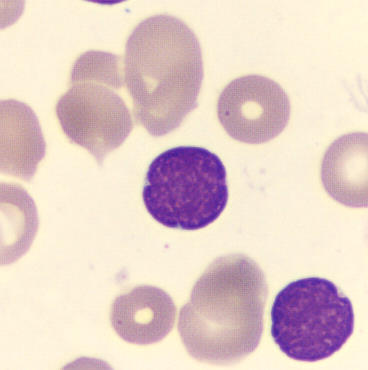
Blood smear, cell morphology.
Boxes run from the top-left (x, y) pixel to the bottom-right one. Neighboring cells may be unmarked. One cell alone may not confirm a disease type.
Follicular lymphoma cell: (139, 142) to (231, 232)
Follicular lymphoma cell: (268, 273) to (354, 362)